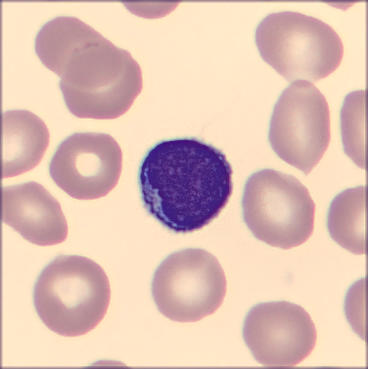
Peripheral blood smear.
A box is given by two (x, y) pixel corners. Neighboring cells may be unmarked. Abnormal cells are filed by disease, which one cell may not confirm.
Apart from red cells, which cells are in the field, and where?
Lymphocyte: (135, 135)-(233, 234)